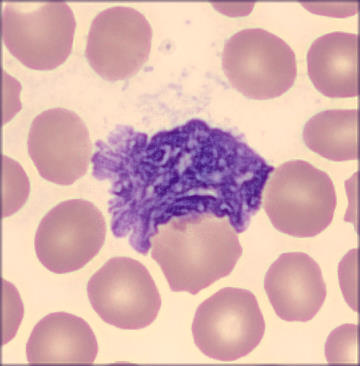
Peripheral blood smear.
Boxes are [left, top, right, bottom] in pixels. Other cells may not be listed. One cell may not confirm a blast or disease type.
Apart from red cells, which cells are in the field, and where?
Lysed cell: [89, 118, 265, 266]